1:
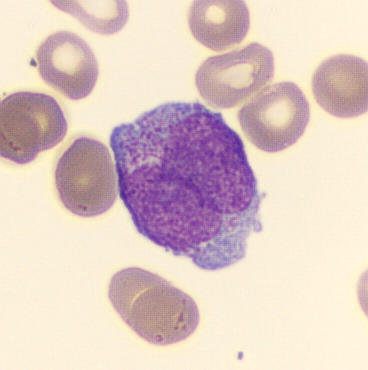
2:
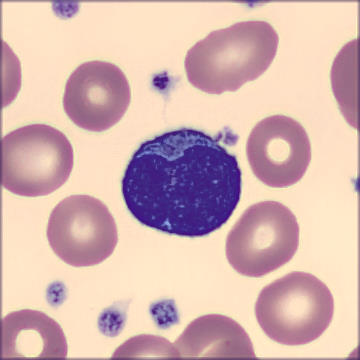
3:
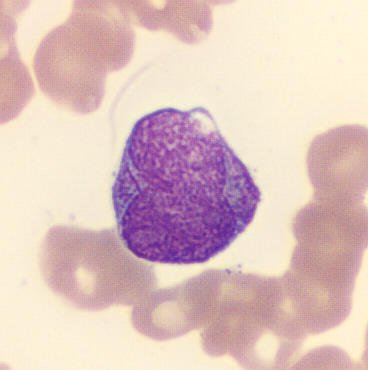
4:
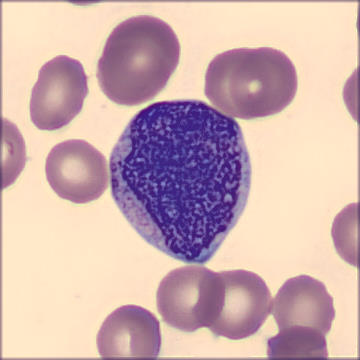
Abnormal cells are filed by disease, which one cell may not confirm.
Cells from blood smears; they may come from different patients.
1: acute promyelocytic leukemia (AML-M3) cell
2: undifferentiated blast
3: acute promyelocytic leukemia (AML-M3) cell
4: acute promyelocytic leukemia (AML-M3) cell